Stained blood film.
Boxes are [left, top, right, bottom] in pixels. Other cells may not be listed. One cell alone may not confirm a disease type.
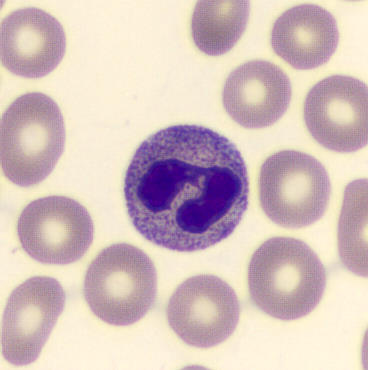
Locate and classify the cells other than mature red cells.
Neutrophil: [121, 120, 253, 256]